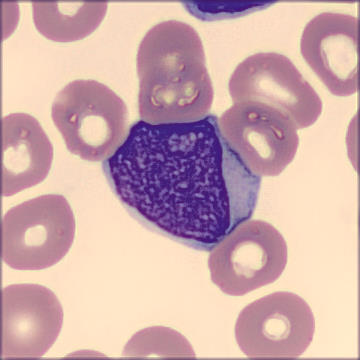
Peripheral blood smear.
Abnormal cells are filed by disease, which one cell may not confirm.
Classified as an undifferentiated blast.